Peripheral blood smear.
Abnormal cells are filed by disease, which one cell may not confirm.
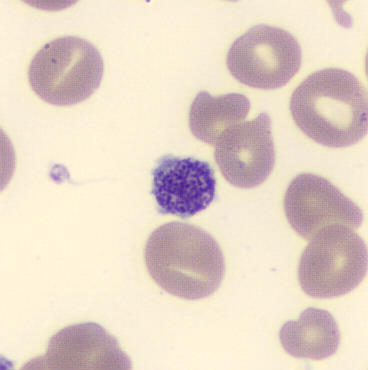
Giant platelet.